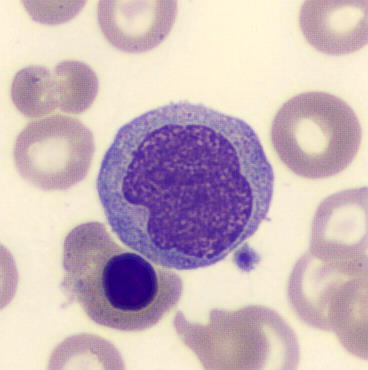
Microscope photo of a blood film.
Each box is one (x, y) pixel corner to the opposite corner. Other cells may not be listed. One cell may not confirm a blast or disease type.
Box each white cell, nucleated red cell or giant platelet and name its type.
Monocyte: (94, 99) to (276, 271)